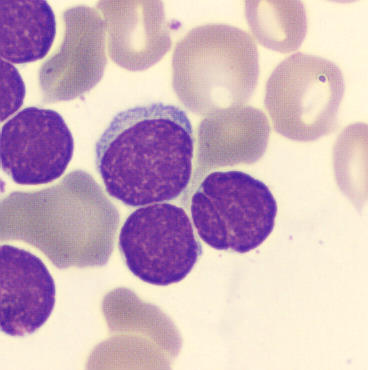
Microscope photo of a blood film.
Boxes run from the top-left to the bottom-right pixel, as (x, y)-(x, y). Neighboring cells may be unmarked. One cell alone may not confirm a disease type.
3 cells are marked: follicular lymphoma cell (2) and lymphocyte (1).
Lymphocyte: (91, 84)-(207, 191)
Follicular lymphoma cell: (108, 193)-(219, 287)
Follicular lymphoma cell: (189, 169)-(278, 253)